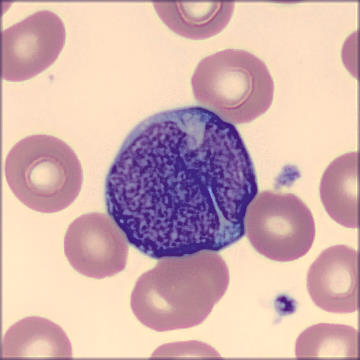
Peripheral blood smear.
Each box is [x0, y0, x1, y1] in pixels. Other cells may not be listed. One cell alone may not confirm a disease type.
[103, 105, 258, 260]: undifferentiated blast